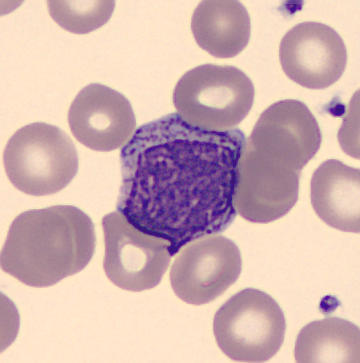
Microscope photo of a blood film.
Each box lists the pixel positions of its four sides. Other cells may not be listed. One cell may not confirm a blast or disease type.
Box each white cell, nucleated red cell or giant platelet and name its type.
Myelocyte: left=114, top=113, right=246, bottom=253